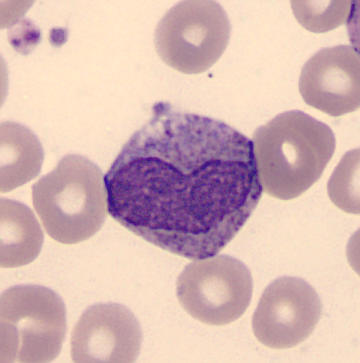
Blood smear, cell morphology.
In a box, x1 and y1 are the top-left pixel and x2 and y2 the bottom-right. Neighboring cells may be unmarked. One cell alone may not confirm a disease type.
Metamyelocyte: x1=101 y1=103 x2=264 y2=260